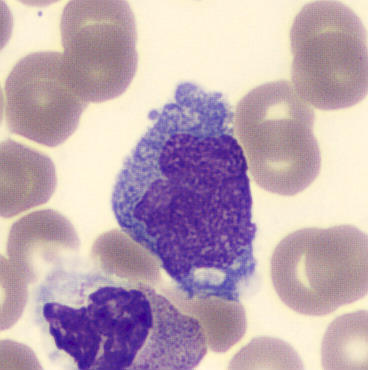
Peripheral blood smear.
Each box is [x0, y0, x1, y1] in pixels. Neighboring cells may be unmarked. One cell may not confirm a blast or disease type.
[108, 80, 259, 307]: monocyte